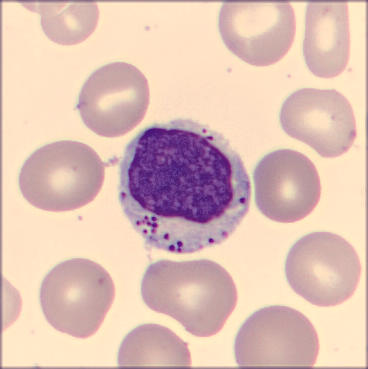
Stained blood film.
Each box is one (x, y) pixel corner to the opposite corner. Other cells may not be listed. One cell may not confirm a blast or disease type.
Large granular lymphocyte: (115, 117) to (251, 257)